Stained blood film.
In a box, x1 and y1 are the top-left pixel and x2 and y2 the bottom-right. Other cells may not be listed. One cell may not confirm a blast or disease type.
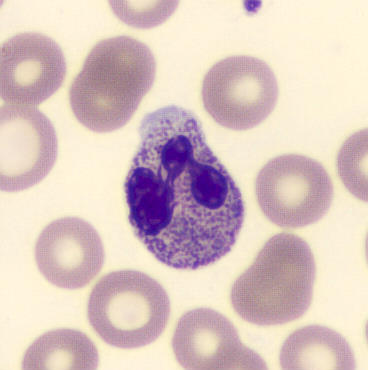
x1=122 y1=105 x2=248 y2=271: neutrophil